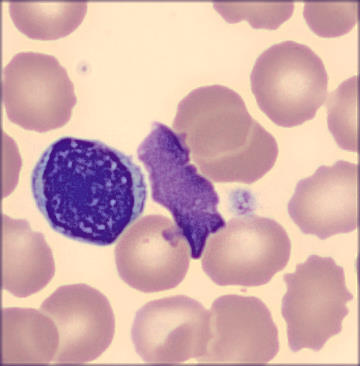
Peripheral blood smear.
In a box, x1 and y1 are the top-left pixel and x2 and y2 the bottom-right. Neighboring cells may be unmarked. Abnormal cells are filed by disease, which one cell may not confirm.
Chronic lymphocytic leukemia cell: x1=21 y1=118 x2=139 y2=248
Lysed cell: x1=136 y1=121 x2=221 y2=258